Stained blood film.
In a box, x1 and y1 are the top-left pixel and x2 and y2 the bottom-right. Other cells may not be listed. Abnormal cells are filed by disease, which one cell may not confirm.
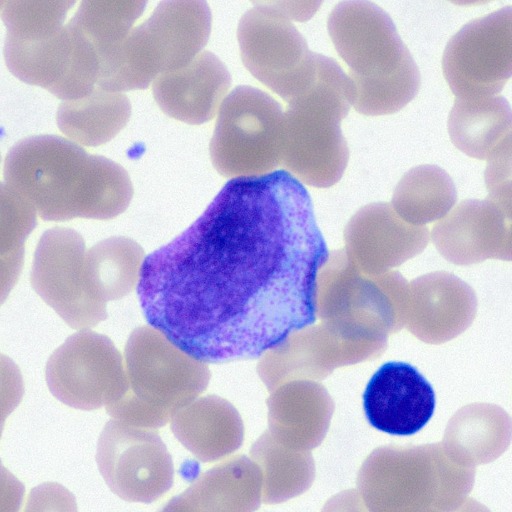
x1=134 y1=167 x2=332 y2=366: promyelocyte